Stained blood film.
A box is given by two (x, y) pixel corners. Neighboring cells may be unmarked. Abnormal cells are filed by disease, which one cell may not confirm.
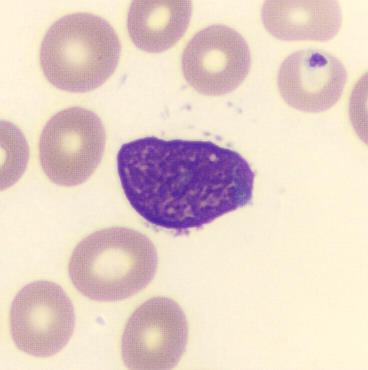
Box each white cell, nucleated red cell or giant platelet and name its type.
Lysed cell: (113, 133)-(258, 237)